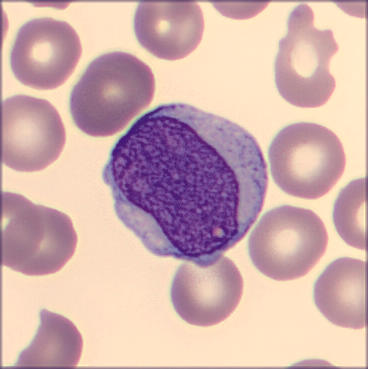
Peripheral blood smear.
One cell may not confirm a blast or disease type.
Cell type: monoblast.